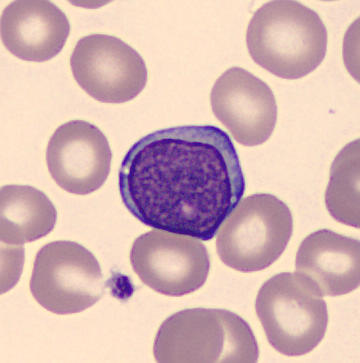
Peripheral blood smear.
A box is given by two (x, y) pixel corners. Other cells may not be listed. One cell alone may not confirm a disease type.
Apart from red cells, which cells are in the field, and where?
Hyperbasophilic/activated lymphocyte: (118, 121)-(246, 241)